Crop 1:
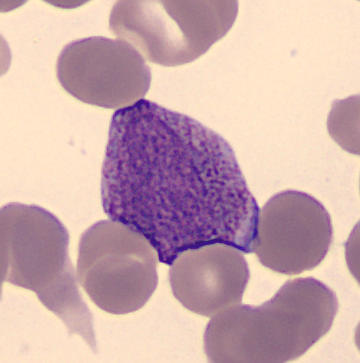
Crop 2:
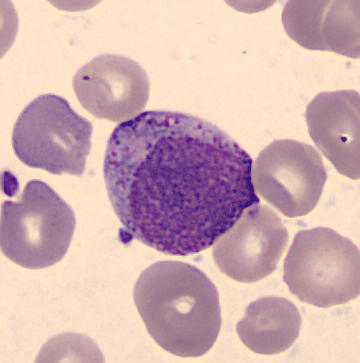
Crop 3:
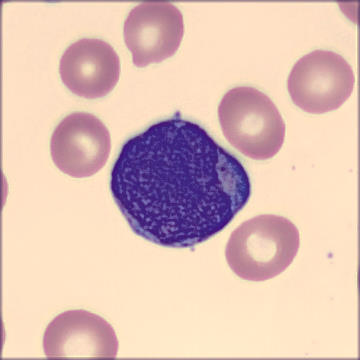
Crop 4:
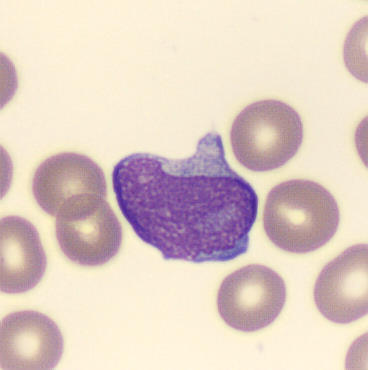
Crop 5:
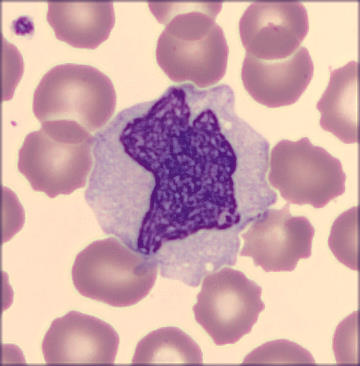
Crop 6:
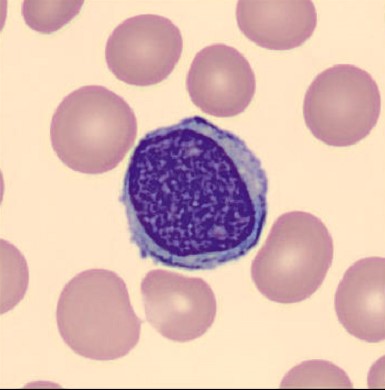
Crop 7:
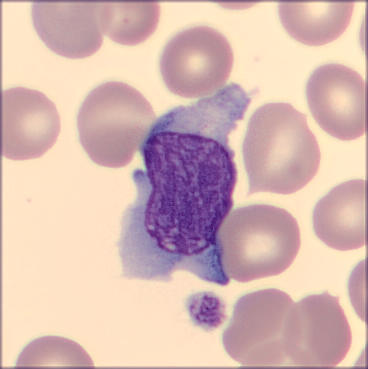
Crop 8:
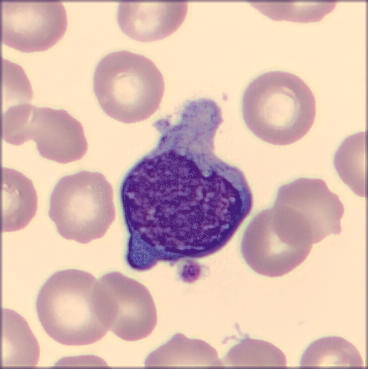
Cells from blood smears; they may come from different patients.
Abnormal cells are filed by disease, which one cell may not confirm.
Crop 1: myeloblast
Crop 2: large granular lymphocyte
Crop 3: acute promyelocytic leukemia (AML-M3) cell
Crop 4: undifferentiated blast
Crop 5: monocyte
Crop 6: mantle cell lymphoma cell
Crop 7: hyperbasophilic/activated lymphocyte
Crop 8: hyperbasophilic/activated lymphocyte